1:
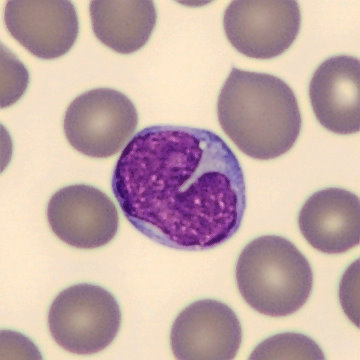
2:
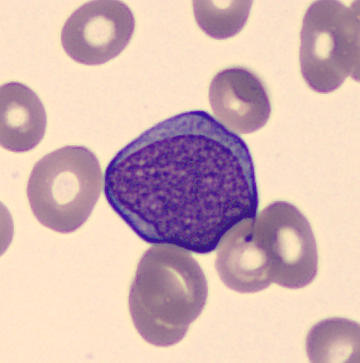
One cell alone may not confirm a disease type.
Cells from blood smears; they may come from different patients.
1: follicular lymphoma cell
2: myeloblast